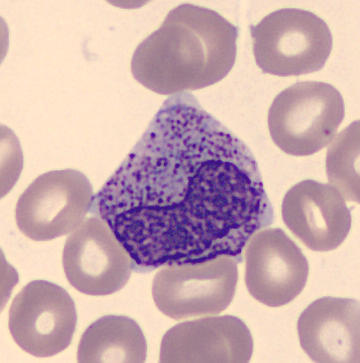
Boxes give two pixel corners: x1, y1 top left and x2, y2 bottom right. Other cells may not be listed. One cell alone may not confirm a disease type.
Blood smear, cell morphology.
Metamyelocyte: x1=94 y1=95 x2=272 y2=275